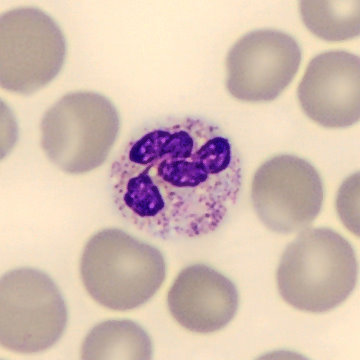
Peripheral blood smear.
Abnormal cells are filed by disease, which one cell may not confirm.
This is a neutrophil.